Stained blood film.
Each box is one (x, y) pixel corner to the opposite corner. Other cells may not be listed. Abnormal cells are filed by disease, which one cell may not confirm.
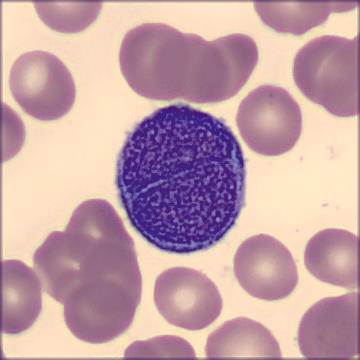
Acute promyelocytic leukemia (AML-M3) cell: (113, 102) to (249, 252)